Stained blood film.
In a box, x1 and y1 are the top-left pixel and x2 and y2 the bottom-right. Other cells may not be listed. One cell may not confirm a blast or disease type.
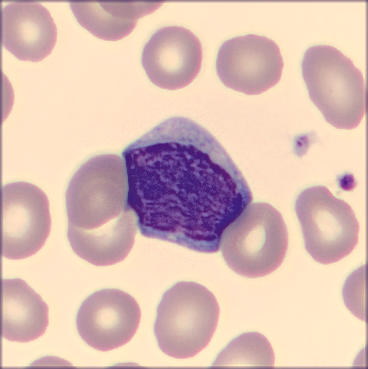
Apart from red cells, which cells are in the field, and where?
Chronic lymphocytic leukemia cell: x1=121 y1=116 x2=253 y2=254